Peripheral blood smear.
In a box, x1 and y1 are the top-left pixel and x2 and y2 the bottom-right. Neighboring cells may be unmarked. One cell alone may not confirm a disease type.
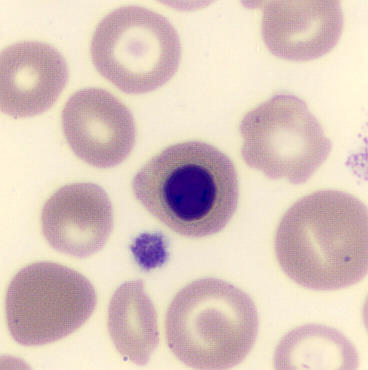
x1=134 y1=137 x2=241 y2=239: erythroblast